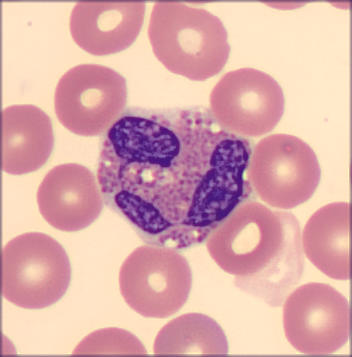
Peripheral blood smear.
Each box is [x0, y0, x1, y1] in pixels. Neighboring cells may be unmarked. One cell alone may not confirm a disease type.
Eosinophil: [95, 101, 251, 250]